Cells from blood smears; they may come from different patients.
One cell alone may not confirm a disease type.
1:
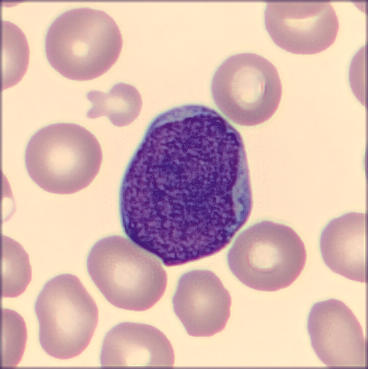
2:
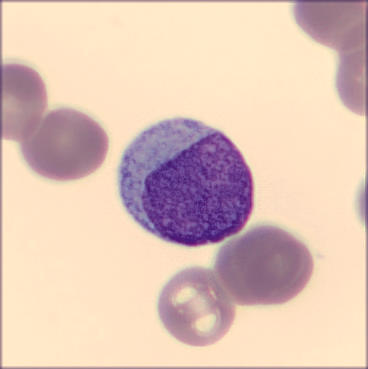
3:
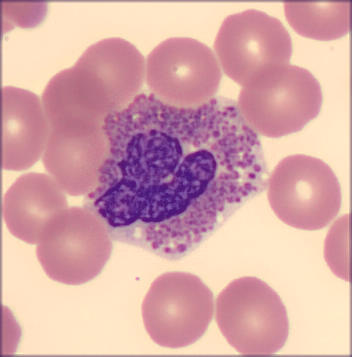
1: lymphoblast
2: myeloblast
3: eosinophil